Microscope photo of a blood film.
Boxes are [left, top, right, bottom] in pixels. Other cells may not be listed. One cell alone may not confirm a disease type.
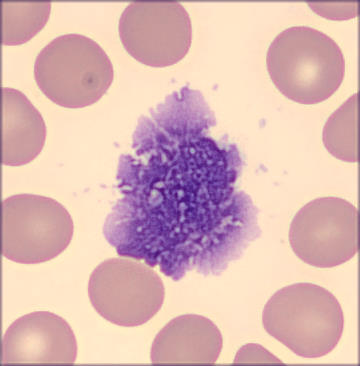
Lysed cell: [100, 89, 256, 281]